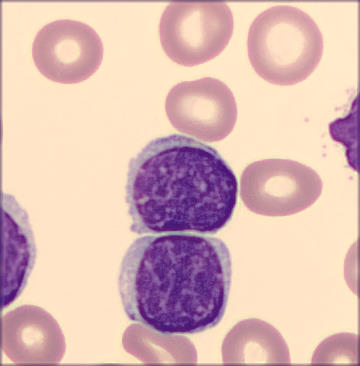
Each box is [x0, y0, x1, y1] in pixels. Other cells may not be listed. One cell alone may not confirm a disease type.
Blood smear, cell morphology.
Chronic lymphocytic leukemia cell: [118, 231, 233, 335]
Chronic lymphocytic leukemia cell: [124, 133, 237, 235]